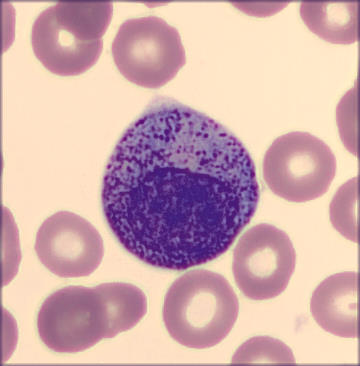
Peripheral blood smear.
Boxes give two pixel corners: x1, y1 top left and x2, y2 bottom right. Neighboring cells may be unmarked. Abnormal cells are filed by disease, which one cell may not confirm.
Myelocyte: x1=96 y1=98 x2=259 y2=273